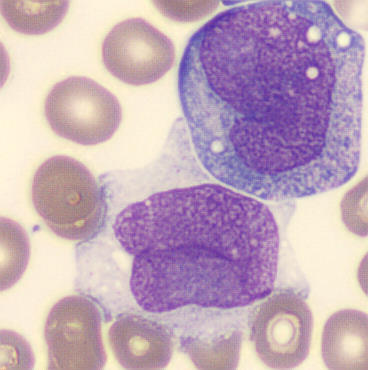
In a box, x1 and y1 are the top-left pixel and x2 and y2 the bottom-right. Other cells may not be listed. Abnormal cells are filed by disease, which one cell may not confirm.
Blood smear, cell morphology.
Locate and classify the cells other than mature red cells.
Monoblast: x1=117 y1=182 x2=281 y2=314
Monoblast: x1=172 y1=0 x2=362 y2=201